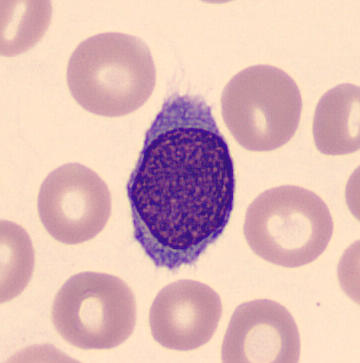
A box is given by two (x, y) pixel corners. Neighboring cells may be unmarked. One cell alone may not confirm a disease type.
Peripheral blood smear.
Marginal zone lymphoma cell: (124, 95)-(237, 269)